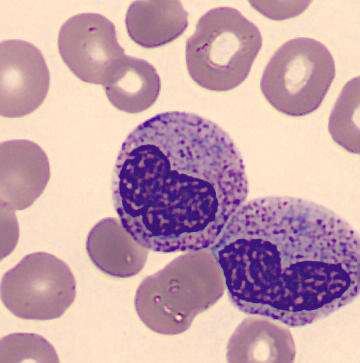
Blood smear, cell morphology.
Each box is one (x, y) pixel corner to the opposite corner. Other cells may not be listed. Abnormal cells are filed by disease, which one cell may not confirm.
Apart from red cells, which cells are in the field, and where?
Metamyelocyte: (109, 110) to (247, 255)
Metamyelocyte: (211, 193) to (359, 329)